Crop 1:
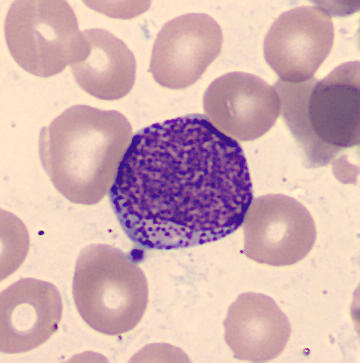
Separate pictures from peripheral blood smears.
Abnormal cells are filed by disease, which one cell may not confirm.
Myelocyte.
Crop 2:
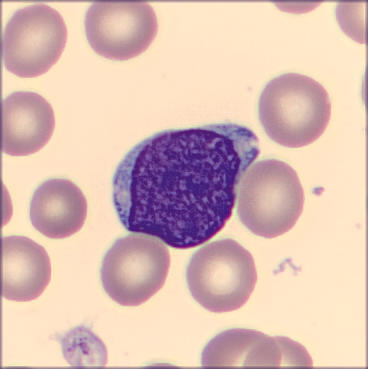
Lymphoblast.
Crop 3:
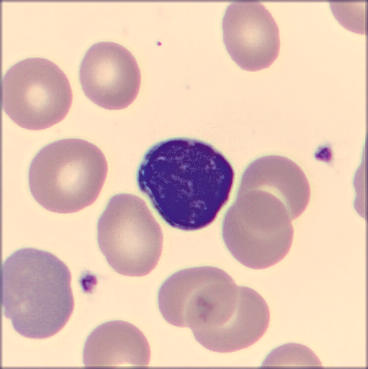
Chronic lymphocytic leukemia cell.
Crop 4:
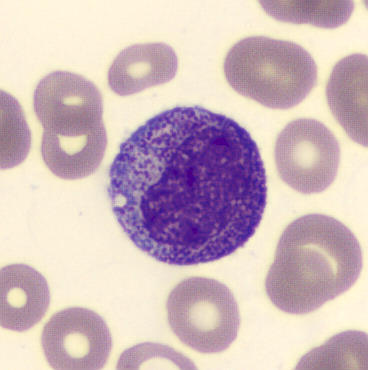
Promyelocyte.
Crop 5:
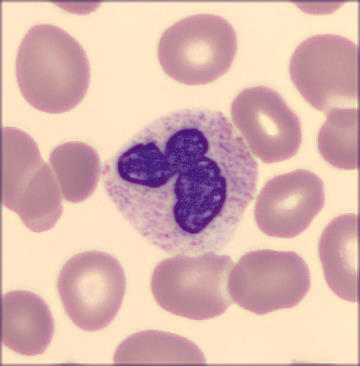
Neutrophil.
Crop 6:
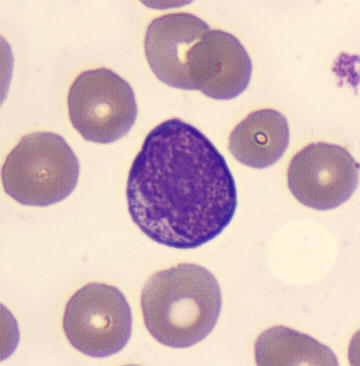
Lymphocyte.